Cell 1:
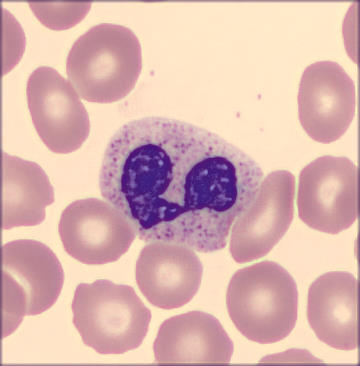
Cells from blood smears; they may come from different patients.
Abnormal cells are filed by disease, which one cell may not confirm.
Neutrophil.
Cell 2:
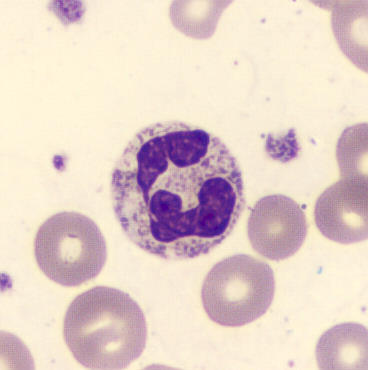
Neutrophil.
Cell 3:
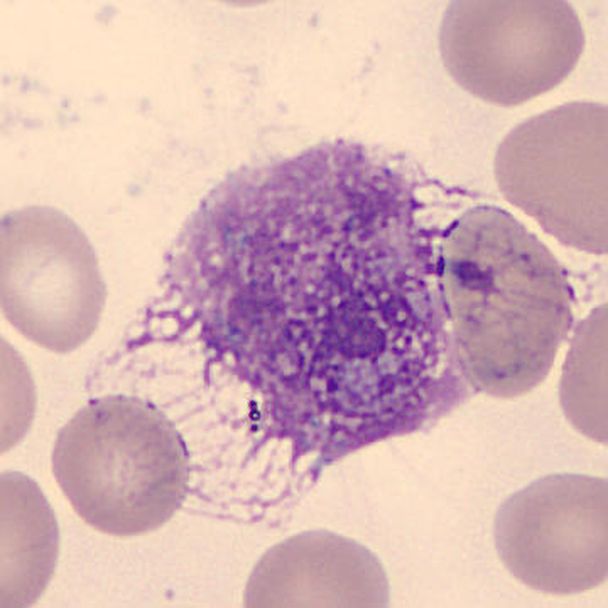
Lysed cell.
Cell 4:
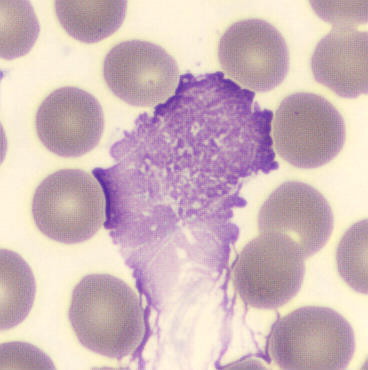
Lysed cell.
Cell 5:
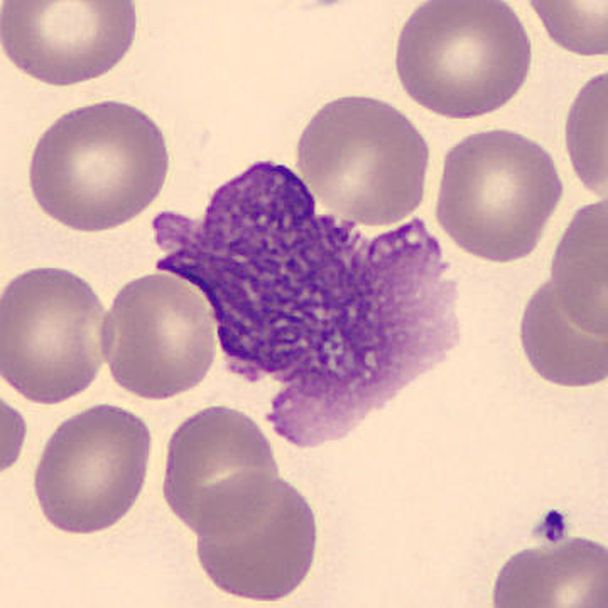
Lysed cell.
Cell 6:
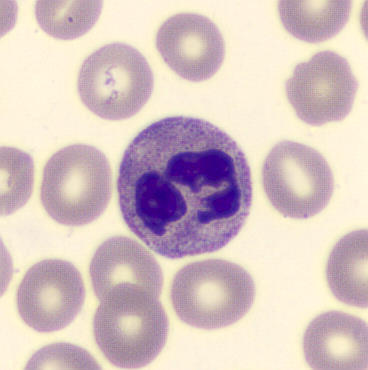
Neutrophil.